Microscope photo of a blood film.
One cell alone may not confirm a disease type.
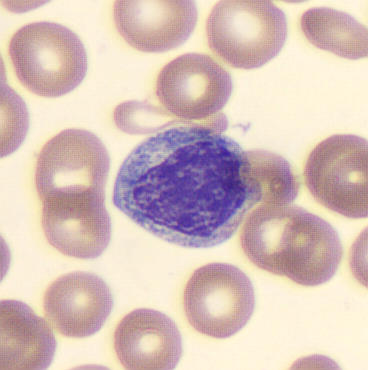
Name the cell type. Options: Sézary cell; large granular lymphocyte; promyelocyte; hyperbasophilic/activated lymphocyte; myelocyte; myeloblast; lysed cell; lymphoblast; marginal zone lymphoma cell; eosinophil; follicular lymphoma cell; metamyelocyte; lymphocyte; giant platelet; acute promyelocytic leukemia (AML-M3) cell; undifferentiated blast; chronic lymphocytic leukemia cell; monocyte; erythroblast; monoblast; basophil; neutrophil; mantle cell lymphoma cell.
Myelocyte.